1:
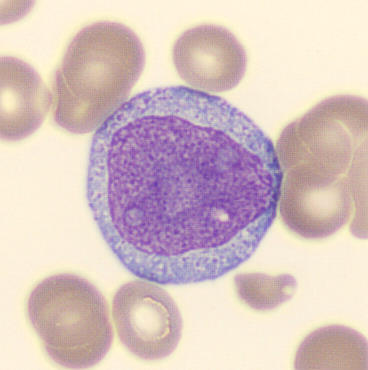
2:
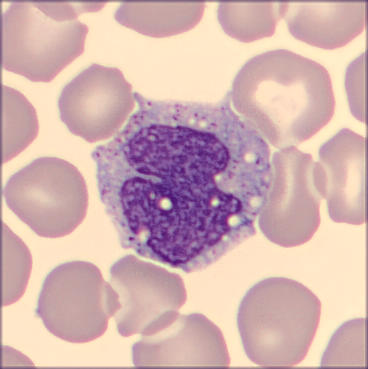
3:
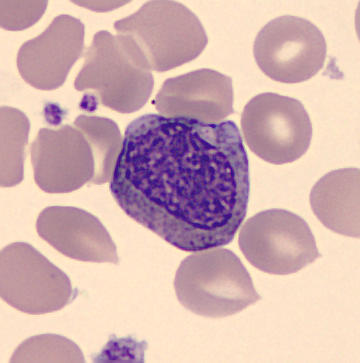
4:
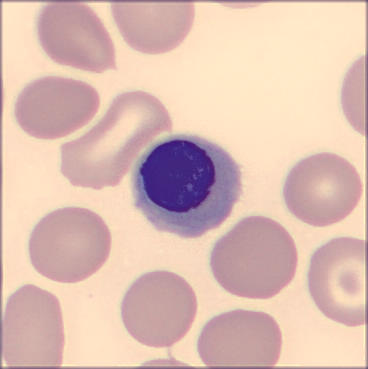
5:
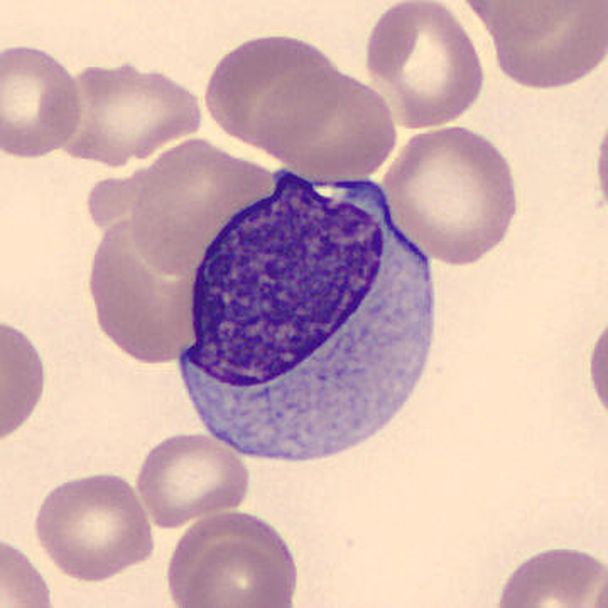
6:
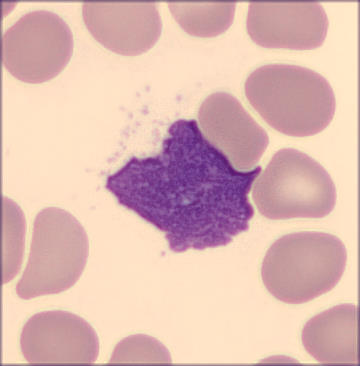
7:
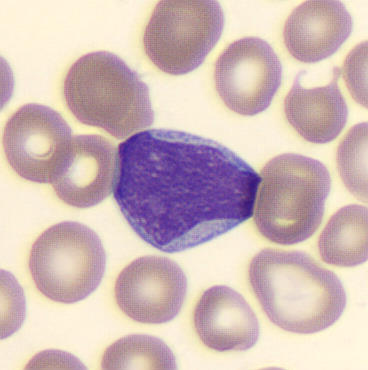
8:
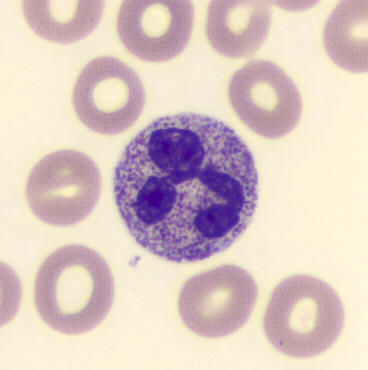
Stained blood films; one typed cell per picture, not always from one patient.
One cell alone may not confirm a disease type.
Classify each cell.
1: monoblast
2: monocyte
3: myelocyte
4: erythroblast
5: lymphocyte
6: lysed cell
7: myeloblast
8: neutrophil